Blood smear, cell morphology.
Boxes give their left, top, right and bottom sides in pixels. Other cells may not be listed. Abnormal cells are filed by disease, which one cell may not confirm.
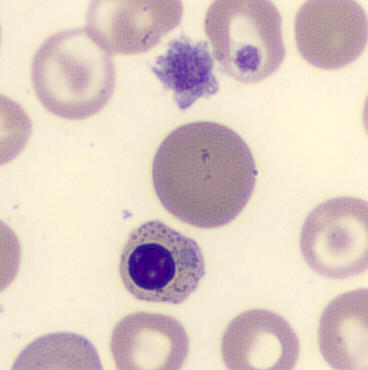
left=142, top=29, right=231, bottom=116: giant platelet